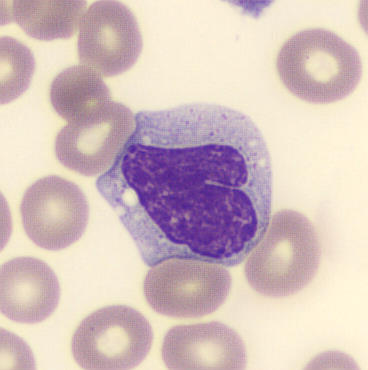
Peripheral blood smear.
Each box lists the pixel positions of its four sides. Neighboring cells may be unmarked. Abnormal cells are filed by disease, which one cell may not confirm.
Monocyte: left=96, top=100, right=276, bottom=275